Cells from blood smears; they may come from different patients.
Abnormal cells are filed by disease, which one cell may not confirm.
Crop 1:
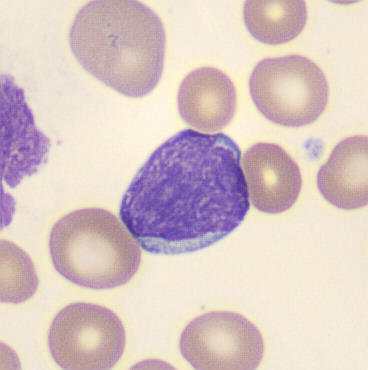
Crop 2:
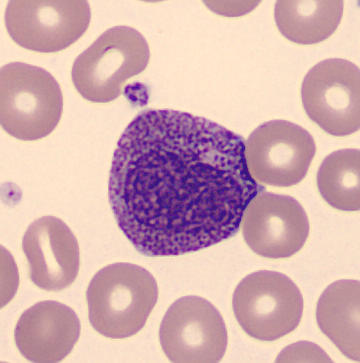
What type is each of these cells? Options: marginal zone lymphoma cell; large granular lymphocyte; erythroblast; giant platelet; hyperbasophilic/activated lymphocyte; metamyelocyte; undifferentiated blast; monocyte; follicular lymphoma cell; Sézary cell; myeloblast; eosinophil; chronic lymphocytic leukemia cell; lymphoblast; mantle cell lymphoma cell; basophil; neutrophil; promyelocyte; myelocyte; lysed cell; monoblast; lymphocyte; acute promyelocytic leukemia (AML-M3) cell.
Crop 1: undifferentiated blast
Crop 2: promyelocyte